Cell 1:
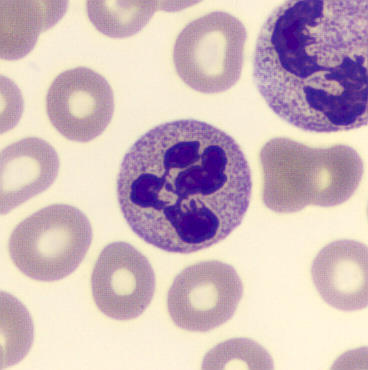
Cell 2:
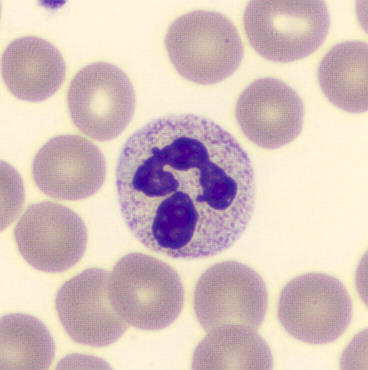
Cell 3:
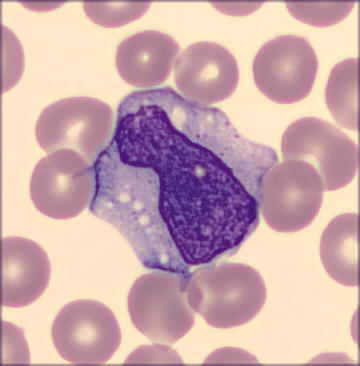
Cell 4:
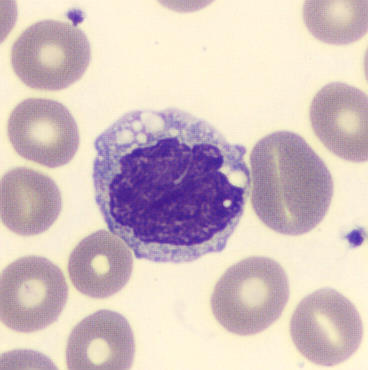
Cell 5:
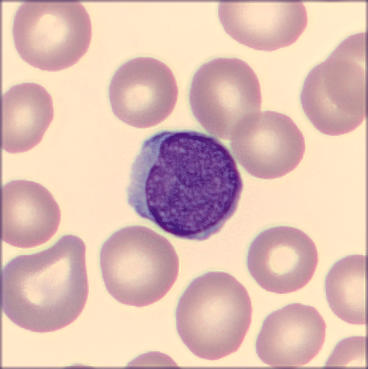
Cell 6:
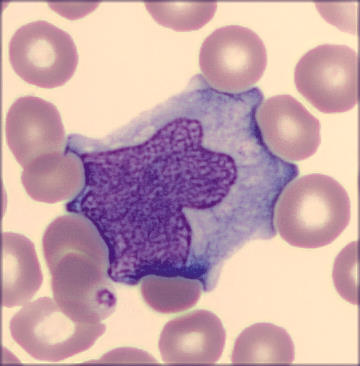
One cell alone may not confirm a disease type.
Stained blood films; one typed cell per picture, not always from one patient.
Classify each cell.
Cell 1: neutrophil
Cell 2: neutrophil
Cell 3: monocyte
Cell 4: monocyte
Cell 5: lymphocyte
Cell 6: hyperbasophilic/activated lymphocyte